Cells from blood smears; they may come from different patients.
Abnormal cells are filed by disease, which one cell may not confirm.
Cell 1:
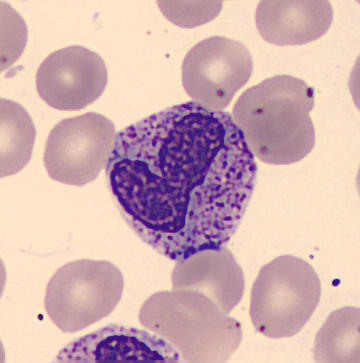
Metamyelocyte.
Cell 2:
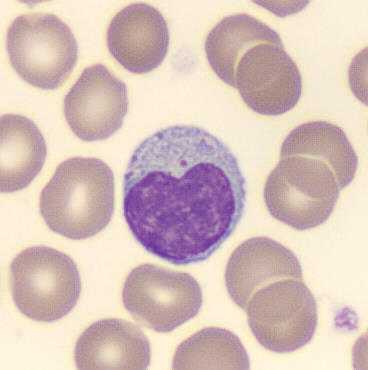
Large granular lymphocyte.
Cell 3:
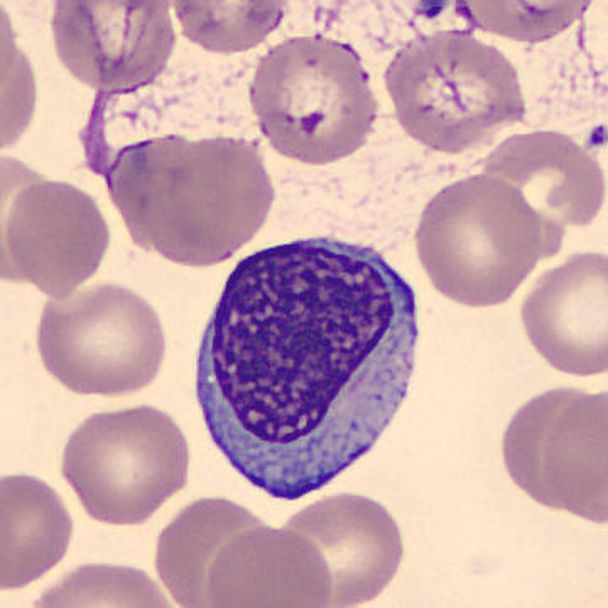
Marginal zone lymphoma cell.
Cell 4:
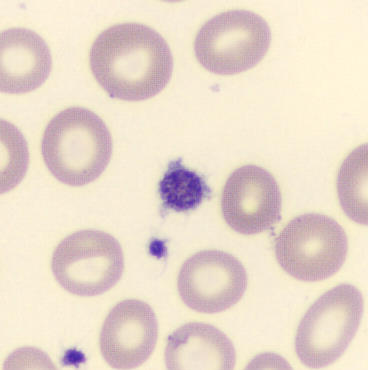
Giant platelet.
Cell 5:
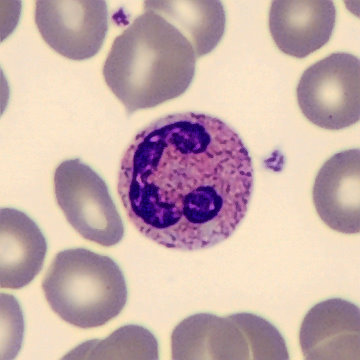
Neutrophil.
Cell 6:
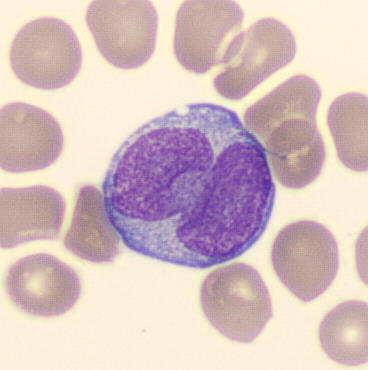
Monoblast.